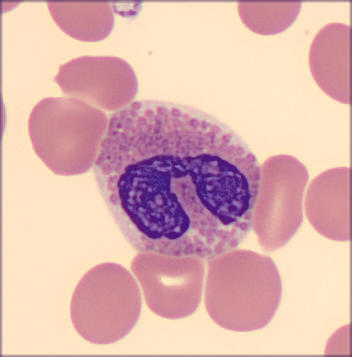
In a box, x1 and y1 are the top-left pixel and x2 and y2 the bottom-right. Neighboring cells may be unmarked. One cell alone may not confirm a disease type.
Microscope photo of a blood film.
x1=91 y1=97 x2=263 y2=262: eosinophil